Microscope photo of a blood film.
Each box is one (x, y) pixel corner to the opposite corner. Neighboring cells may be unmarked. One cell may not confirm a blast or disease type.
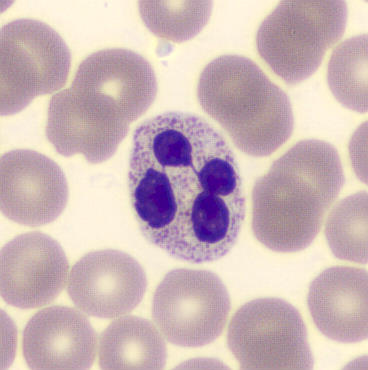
Neutrophil: (126, 109) to (247, 265)